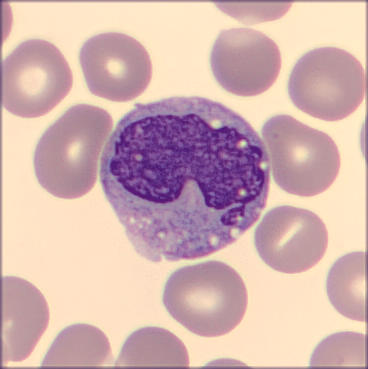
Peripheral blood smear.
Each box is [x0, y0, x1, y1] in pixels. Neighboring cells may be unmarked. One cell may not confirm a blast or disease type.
Monocyte: [97, 93, 272, 264]